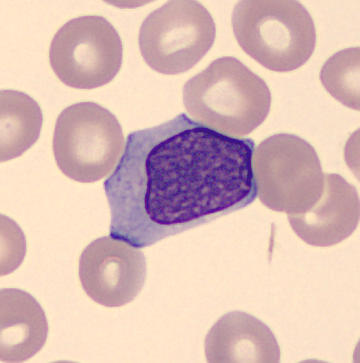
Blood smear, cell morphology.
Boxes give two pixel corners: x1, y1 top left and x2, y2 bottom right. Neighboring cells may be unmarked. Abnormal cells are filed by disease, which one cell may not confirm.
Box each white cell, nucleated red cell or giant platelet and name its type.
Hyperbasophilic/activated lymphocyte: x1=103 y1=110 x2=255 y2=248